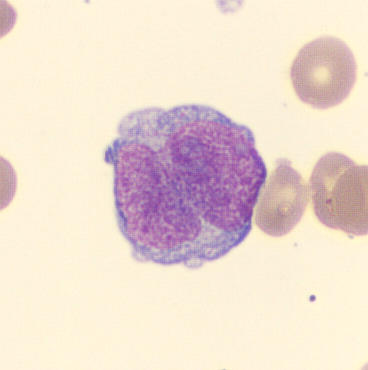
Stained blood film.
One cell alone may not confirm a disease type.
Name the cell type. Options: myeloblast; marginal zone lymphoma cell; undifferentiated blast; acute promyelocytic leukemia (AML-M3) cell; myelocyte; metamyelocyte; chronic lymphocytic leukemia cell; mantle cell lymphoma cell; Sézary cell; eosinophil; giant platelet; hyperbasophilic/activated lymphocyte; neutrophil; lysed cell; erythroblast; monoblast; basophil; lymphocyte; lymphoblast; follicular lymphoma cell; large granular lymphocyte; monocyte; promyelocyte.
The cell is an acute promyelocytic leukemia (AML-M3) cell.